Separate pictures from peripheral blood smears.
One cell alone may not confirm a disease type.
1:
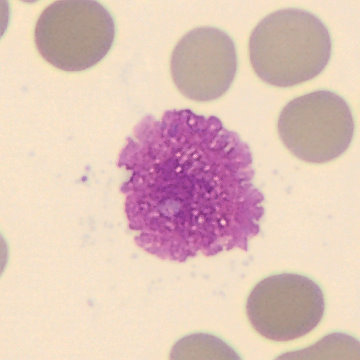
Lysed cell.
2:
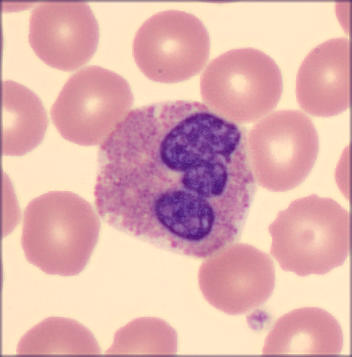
Eosinophil.
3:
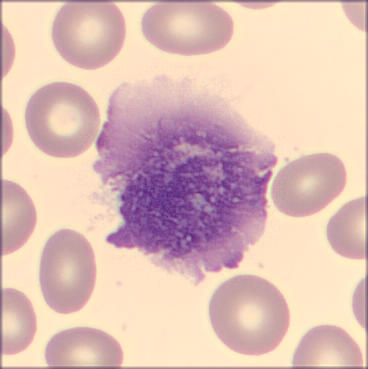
Lysed cell.
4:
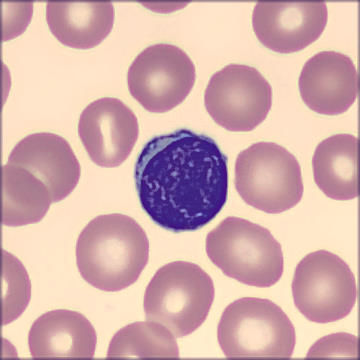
Chronic lymphocytic leukemia cell.
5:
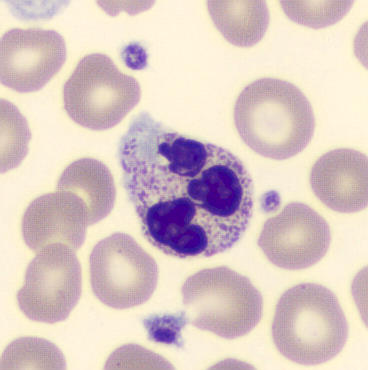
Neutrophil.
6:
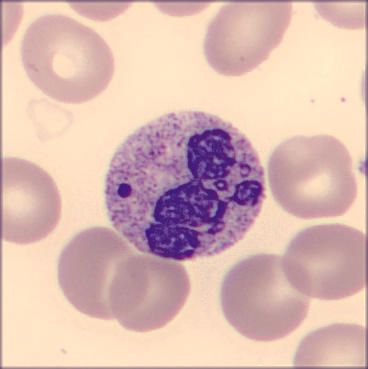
Neutrophil.